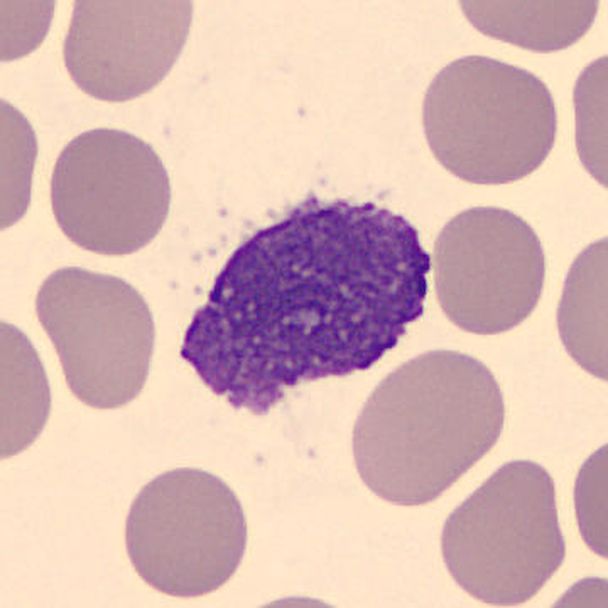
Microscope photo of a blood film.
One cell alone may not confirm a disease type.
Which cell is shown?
Lysed cell.